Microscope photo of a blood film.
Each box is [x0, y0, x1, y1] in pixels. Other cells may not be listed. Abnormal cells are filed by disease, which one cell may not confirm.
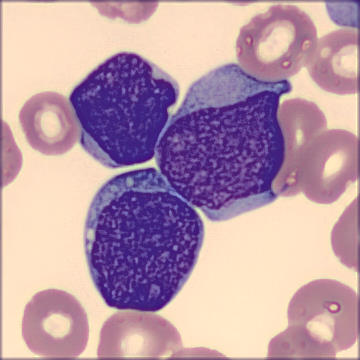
Undifferentiated blast: [67, 50, 178, 170]
Undifferentiated blast: [77, 175, 188, 305]
Undifferentiated blast: [158, 63, 296, 223]
3 cells are marked: undifferentiated blast (3).